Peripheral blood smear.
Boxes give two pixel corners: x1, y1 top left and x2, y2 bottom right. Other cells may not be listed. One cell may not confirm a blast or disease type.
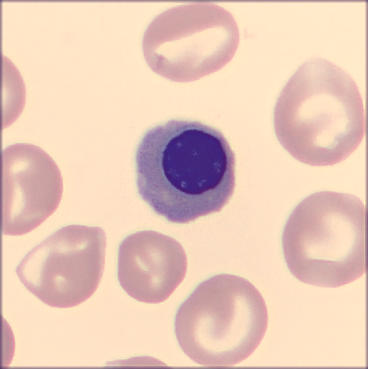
Erythroblast: x1=133 y1=117 x2=236 y2=222